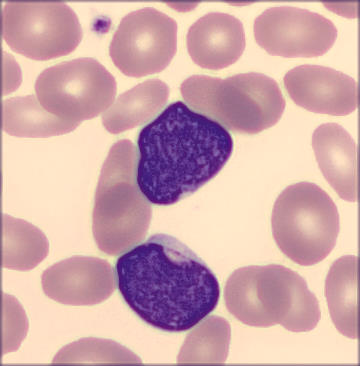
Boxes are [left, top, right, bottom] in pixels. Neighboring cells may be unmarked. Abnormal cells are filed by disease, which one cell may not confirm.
Peripheral blood smear.
Lymphoblast: [112, 231, 220, 332]
Lymphoblast: [134, 100, 233, 205]